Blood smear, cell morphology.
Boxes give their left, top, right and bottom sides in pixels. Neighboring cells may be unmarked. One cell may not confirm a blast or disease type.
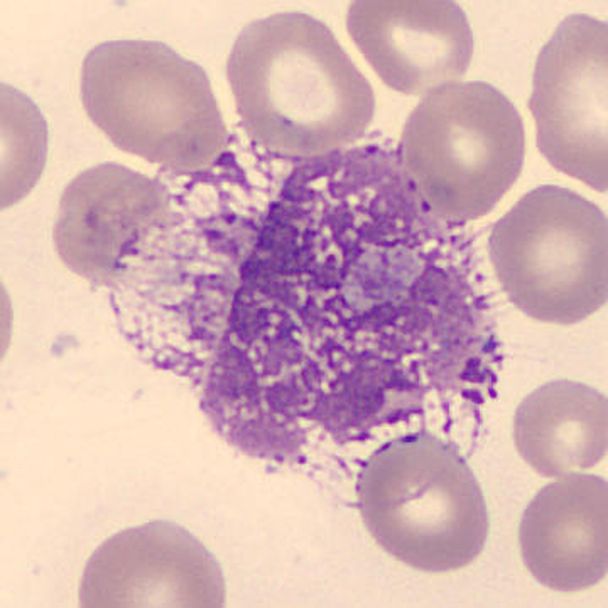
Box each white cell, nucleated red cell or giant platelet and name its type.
Lysed cell: left=112, top=117, right=506, bottom=514